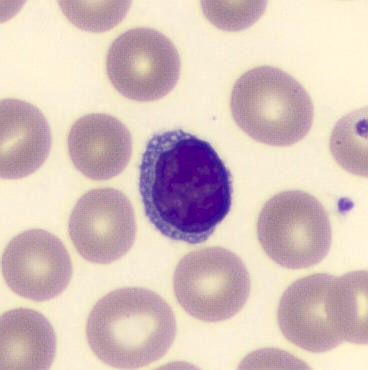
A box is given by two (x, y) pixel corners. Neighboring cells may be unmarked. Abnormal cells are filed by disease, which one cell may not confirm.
Peripheral blood smear.
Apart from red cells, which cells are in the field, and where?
Lymphocyte: (136, 126)-(235, 245)